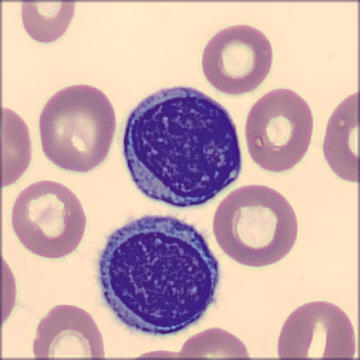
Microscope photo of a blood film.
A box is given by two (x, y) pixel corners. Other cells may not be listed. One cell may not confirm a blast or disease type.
(95, 212)-(221, 336): lymphocyte
(122, 84)-(242, 209): lymphocyte